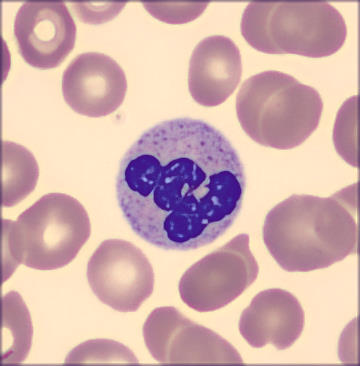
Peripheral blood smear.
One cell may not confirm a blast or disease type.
Cell type: neutrophil.